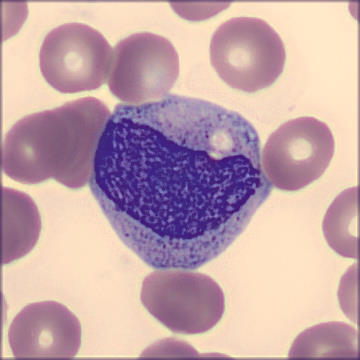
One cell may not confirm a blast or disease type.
Peripheral blood smear.
Cell type: acute promyelocytic leukemia (AML-M3) cell.